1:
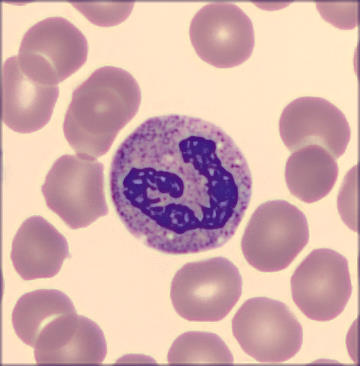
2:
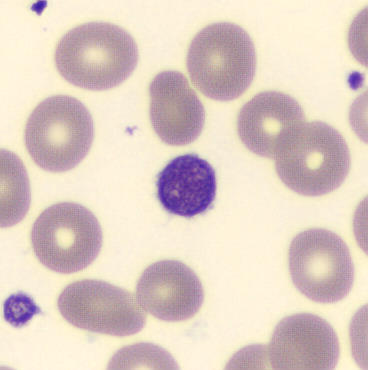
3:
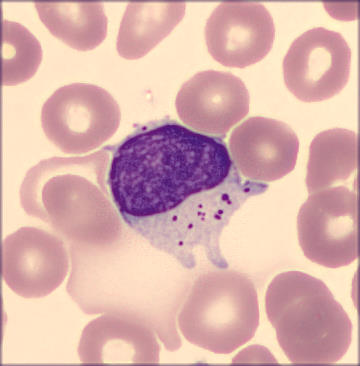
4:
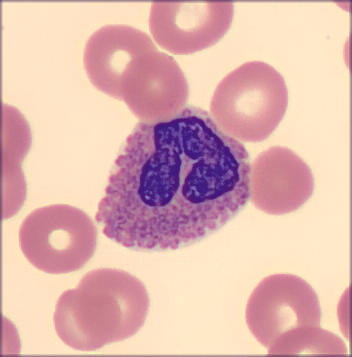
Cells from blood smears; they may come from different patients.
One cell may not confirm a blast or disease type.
1: neutrophil
2: giant platelet
3: large granular lymphocyte
4: eosinophil